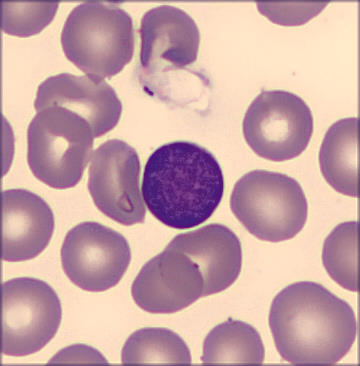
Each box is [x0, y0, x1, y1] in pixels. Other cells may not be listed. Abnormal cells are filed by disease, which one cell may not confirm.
Stained blood film.
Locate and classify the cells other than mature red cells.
Follicular lymphoma cell: [140, 138, 225, 229]